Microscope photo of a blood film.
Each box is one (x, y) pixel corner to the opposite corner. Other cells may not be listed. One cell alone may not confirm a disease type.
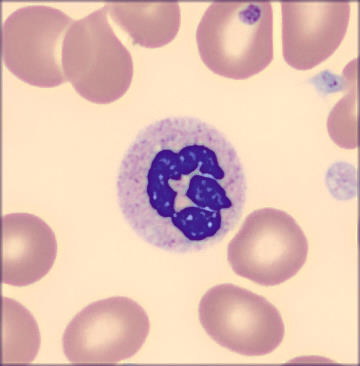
Neutrophil: (113, 115) to (248, 257)